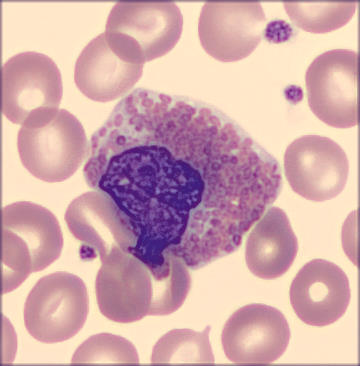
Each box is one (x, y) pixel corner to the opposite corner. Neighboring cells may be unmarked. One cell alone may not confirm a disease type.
Blood smear, cell morphology.
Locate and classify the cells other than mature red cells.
Eosinophil: (82, 86) to (281, 276)